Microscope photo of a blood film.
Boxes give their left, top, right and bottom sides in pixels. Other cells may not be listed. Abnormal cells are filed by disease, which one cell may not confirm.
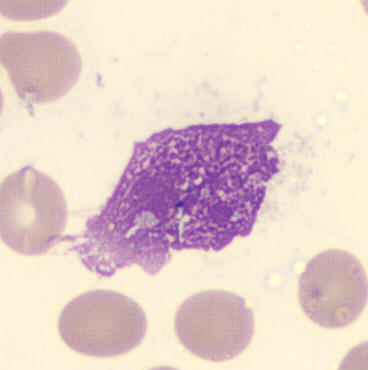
Lysed cell: left=74, top=117, right=282, bottom=275